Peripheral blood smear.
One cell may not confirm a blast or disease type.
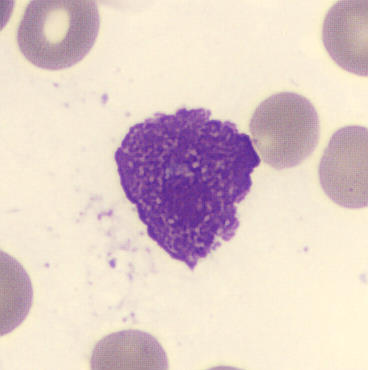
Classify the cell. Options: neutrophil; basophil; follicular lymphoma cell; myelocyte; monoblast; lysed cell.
Lysed cell.